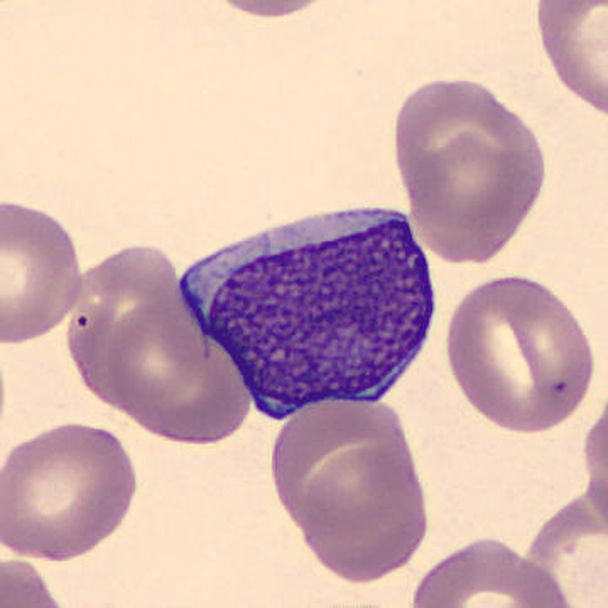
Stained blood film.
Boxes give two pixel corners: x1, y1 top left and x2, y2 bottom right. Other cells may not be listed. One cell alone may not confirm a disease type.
x1=182 y1=203 x2=438 y2=423: myeloblast